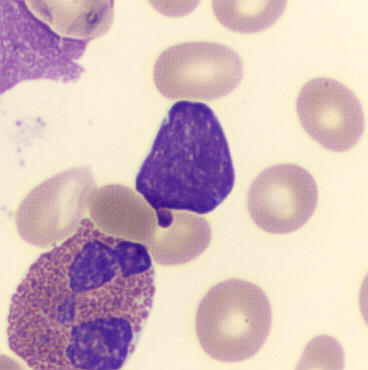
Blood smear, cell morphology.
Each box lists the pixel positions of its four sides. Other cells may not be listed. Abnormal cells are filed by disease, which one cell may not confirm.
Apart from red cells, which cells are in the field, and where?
Eosinophil: left=3, top=219, right=161, bottom=370
Mantle cell lymphoma cell: left=135, top=98, right=238, bottom=216